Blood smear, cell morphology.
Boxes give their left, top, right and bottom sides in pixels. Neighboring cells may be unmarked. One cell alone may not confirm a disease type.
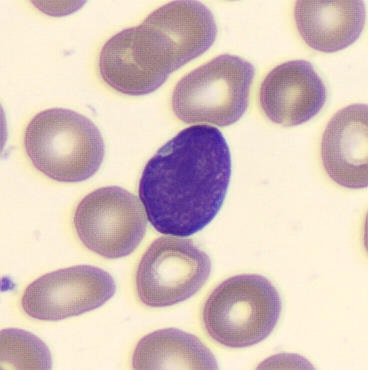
Lymphoblast: left=135, top=121, right=237, bottom=239